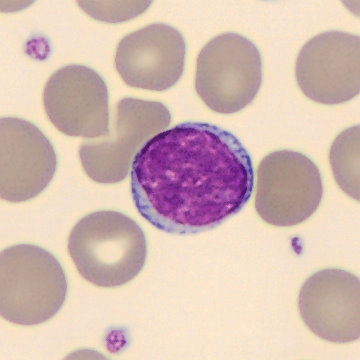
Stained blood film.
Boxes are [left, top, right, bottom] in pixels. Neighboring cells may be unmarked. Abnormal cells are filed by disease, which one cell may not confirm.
Chronic lymphocytic leukemia cell: [128, 118, 256, 236]